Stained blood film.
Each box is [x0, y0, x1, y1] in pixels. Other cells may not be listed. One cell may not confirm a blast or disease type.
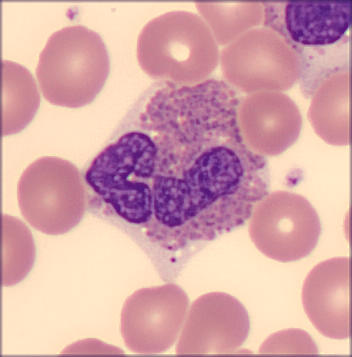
[82, 75, 263, 284]: eosinophil
[263, 0, 351, 100]: eosinophil